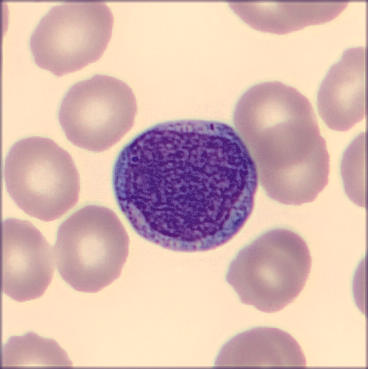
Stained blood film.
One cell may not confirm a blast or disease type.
Myeloblast.